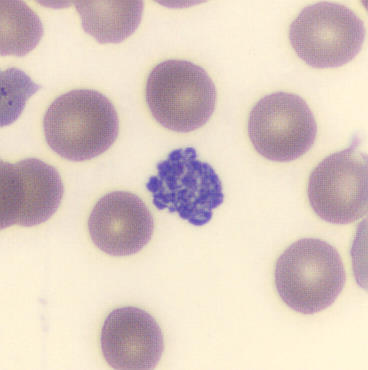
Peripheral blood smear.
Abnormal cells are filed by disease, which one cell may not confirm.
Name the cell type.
The cell is a giant platelet.